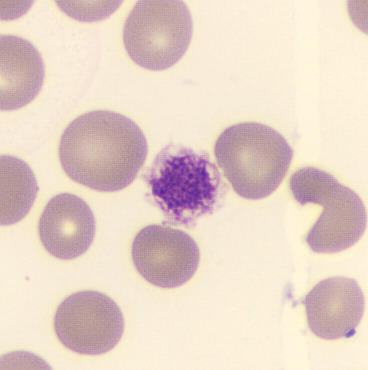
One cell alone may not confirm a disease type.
Microscope photo of a blood film.
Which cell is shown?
Giant platelet.